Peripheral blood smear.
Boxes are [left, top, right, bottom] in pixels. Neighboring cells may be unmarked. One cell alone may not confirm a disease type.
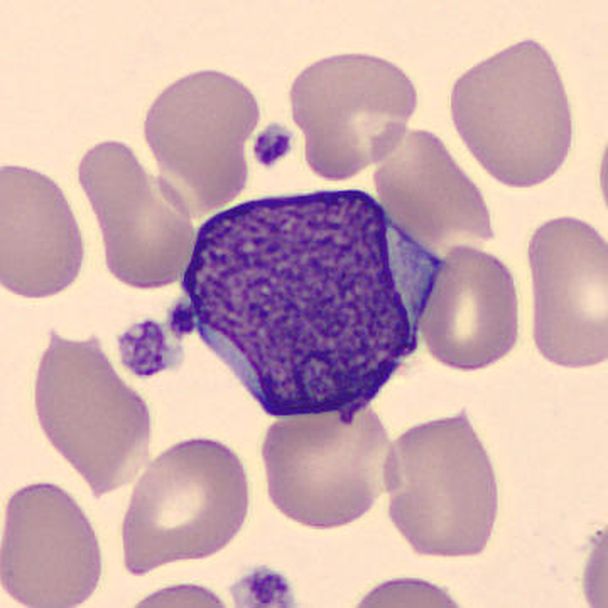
Myeloblast: [173, 191, 435, 419]